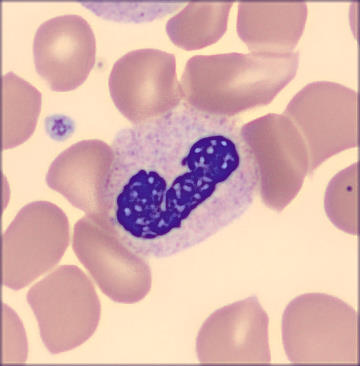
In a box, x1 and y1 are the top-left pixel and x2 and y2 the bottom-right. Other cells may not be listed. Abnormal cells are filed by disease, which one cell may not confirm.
Microscope photo of a blood film.
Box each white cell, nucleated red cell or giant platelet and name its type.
Neutrophil: x1=101 y1=101 x2=259 y2=259